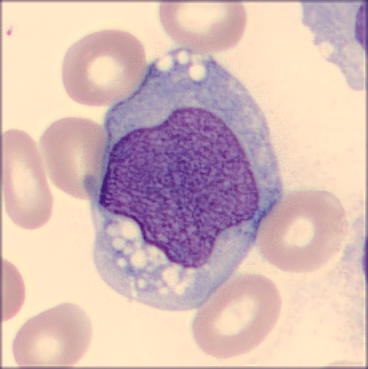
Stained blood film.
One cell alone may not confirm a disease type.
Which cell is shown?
This is a monoblast.